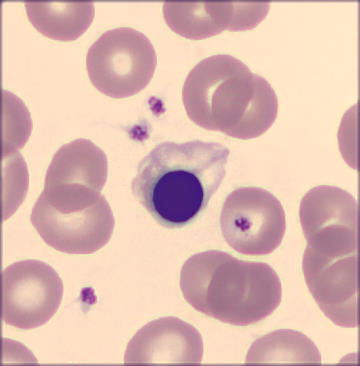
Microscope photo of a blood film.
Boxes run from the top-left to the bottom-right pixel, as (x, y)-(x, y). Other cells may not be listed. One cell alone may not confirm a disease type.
Erythroblast: (133, 140)-(232, 224)